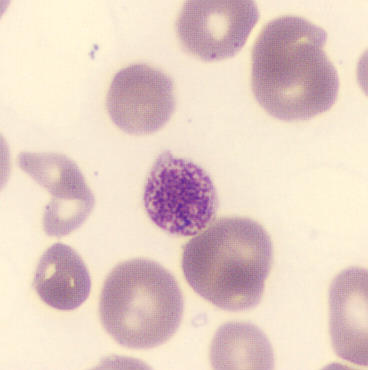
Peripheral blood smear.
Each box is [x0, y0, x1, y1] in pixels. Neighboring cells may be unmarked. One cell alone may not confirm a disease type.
Giant platelet: [140, 151, 222, 237]